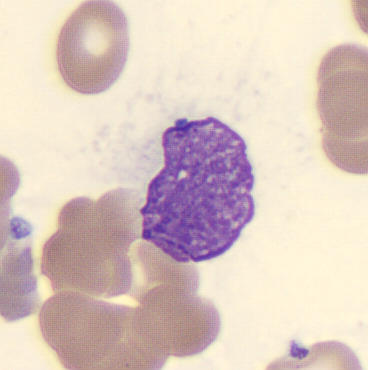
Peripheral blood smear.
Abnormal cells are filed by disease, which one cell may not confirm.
Cell type: lysed cell.